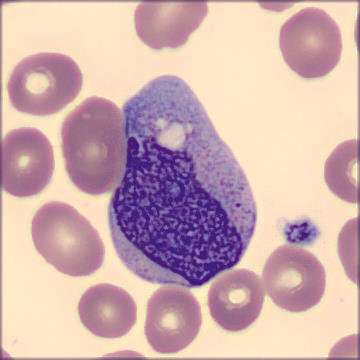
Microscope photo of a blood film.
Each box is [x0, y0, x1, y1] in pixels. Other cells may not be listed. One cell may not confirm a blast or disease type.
[105, 75, 257, 289]: acute promyelocytic leukemia (AML-M3) cell